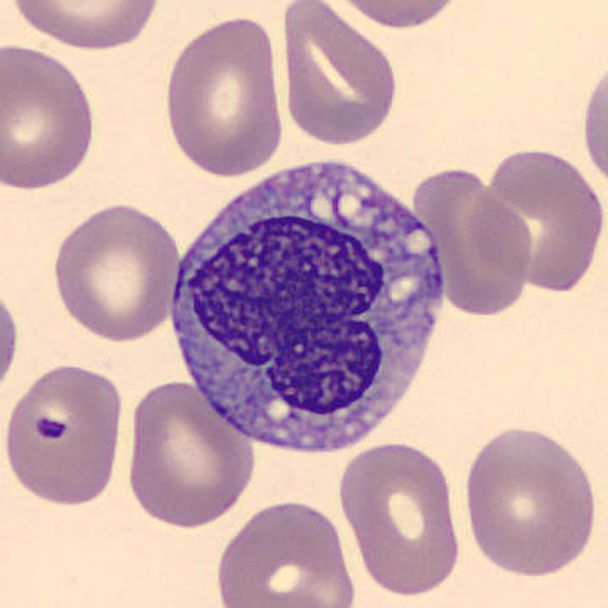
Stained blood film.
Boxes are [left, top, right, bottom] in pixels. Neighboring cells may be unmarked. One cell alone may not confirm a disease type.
Monocyte: [168, 160, 445, 456]